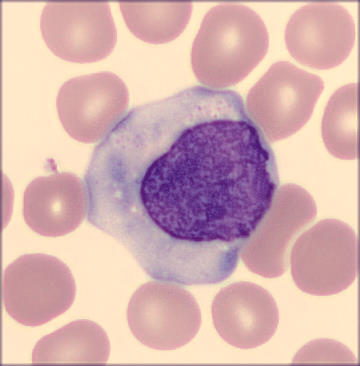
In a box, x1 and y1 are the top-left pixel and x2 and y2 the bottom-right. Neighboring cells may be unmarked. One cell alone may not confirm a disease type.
Peripheral blood smear.
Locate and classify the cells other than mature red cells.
Hyperbasophilic/activated lymphocyte: x1=83 y1=84 x2=274 y2=286